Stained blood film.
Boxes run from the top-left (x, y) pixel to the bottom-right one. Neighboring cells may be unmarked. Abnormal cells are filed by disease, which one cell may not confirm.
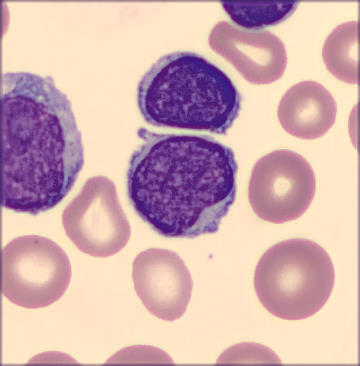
Chronic lymphocytic leukemia cell: (0, 69) to (83, 216)
Chronic lymphocytic leukemia cell: (125, 133) to (239, 239)
Chronic lymphocytic leukemia cell: (135, 49) to (241, 135)
3 cells are marked: chronic lymphocytic leukemia cell (3).